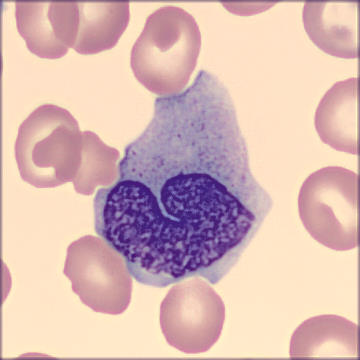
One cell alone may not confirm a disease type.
Microscope photo of a blood film.
Classified as a monocyte.